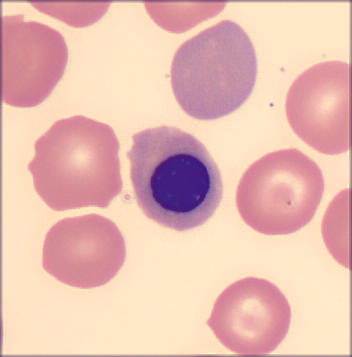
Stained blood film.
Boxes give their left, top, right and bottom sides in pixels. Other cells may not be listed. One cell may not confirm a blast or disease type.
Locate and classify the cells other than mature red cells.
Erythroblast: left=128, top=125, right=223, bottom=232